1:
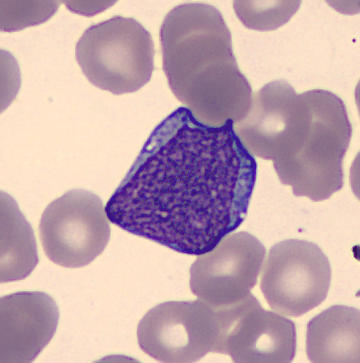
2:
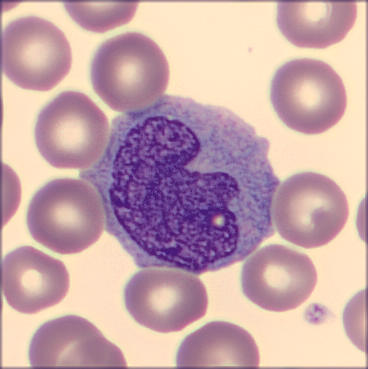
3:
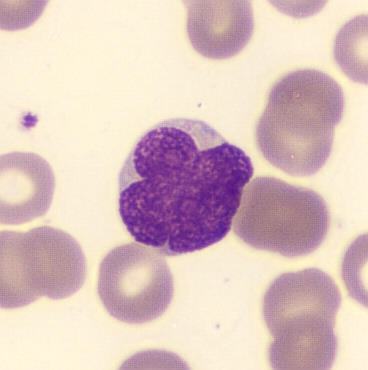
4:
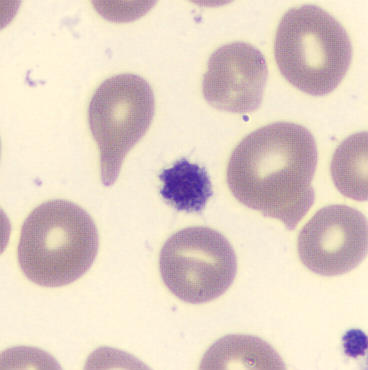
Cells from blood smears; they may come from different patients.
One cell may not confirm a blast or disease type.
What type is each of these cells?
1: myeloblast
2: monocyte
3: myeloblast
4: giant platelet